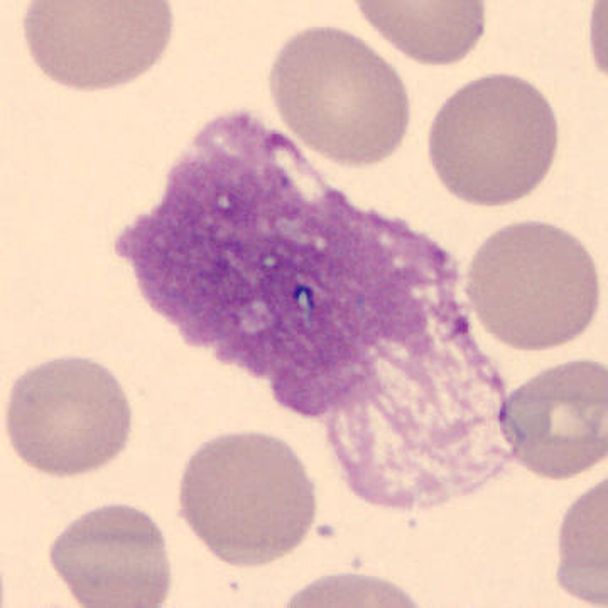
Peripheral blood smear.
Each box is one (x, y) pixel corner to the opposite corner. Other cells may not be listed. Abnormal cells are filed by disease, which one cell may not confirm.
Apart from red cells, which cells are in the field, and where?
Lysed cell: (123, 106) to (496, 505)